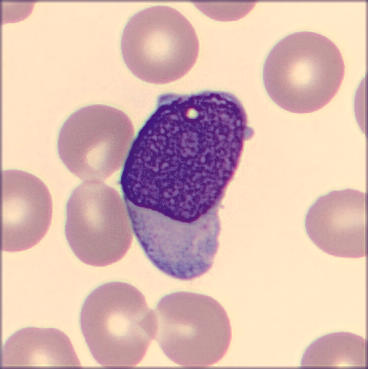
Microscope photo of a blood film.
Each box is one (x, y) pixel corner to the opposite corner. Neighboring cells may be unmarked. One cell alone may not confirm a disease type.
Myeloblast: (119, 88) to (249, 283)